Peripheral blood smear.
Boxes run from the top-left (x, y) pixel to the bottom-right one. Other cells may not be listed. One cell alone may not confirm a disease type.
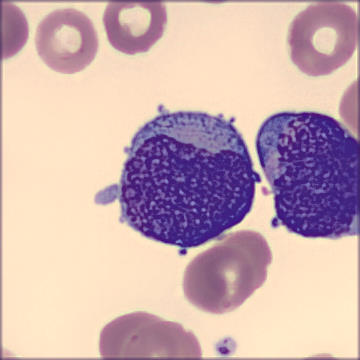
Undifferentiated blast: (115, 105) to (257, 249)
Undifferentiated blast: (259, 107) to (354, 249)